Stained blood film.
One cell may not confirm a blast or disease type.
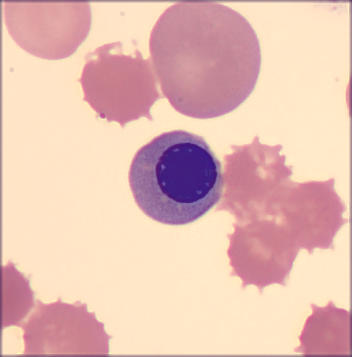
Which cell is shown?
This is an erythroblast.